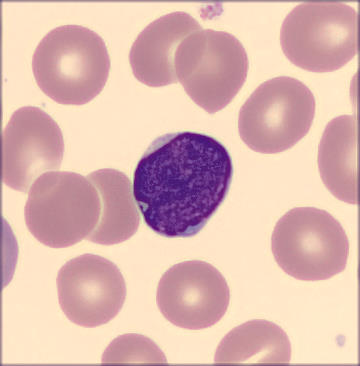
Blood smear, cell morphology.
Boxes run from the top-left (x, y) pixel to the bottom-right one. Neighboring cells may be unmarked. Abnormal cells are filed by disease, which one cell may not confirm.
Follicular lymphoma cell: (131, 129) to (234, 239)